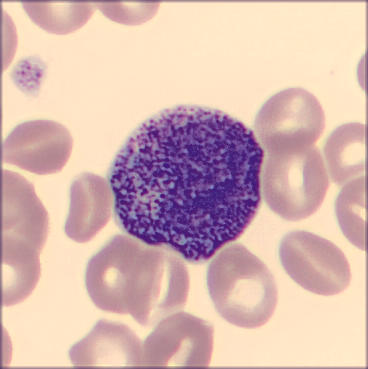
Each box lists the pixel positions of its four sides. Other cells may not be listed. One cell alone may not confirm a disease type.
Blood smear, cell morphology.
Myelocyte: left=106, top=102, right=265, bottom=262